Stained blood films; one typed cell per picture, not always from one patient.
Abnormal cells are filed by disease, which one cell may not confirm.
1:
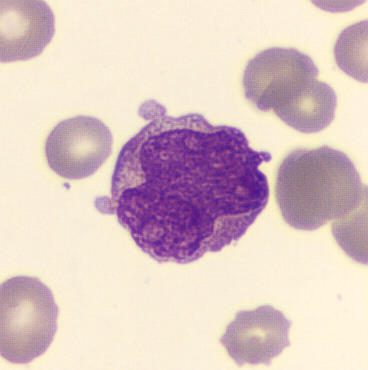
Acute promyelocytic leukemia (AML-M3) cell.
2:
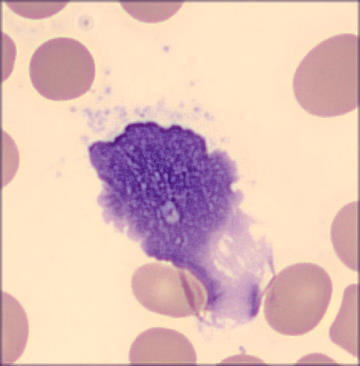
Lysed cell.